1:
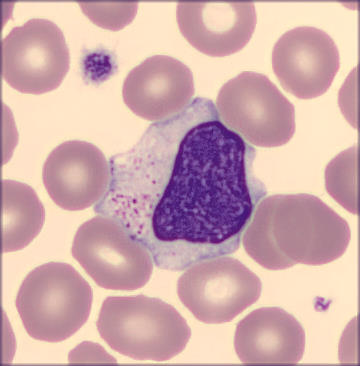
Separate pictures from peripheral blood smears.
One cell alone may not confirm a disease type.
Large granular lymphocyte.
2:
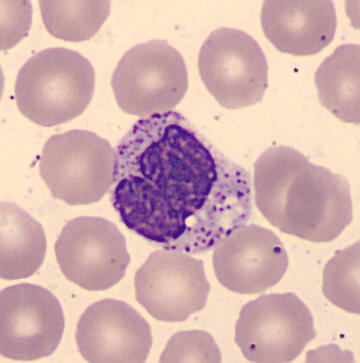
Metamyelocyte.
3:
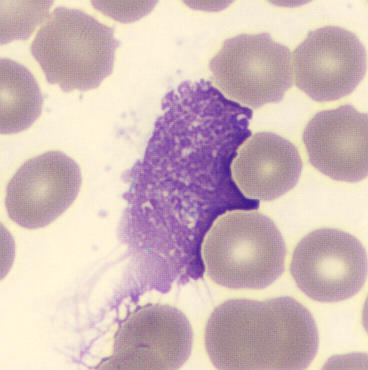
Lysed cell.